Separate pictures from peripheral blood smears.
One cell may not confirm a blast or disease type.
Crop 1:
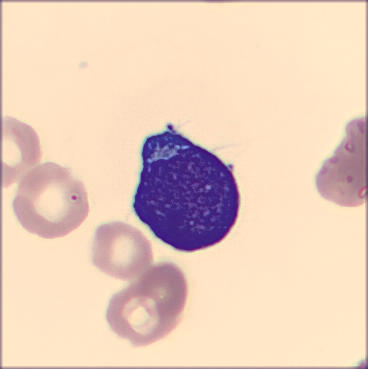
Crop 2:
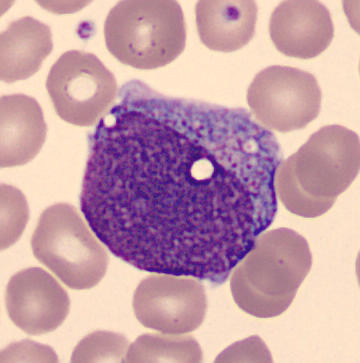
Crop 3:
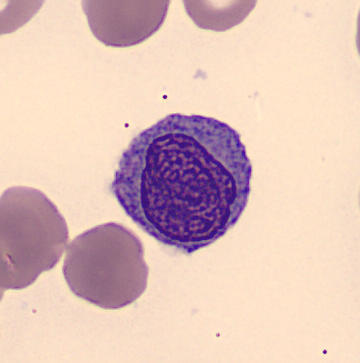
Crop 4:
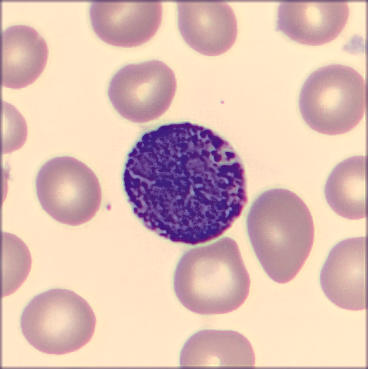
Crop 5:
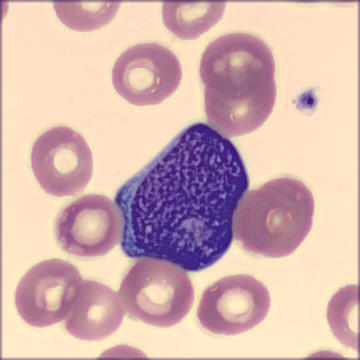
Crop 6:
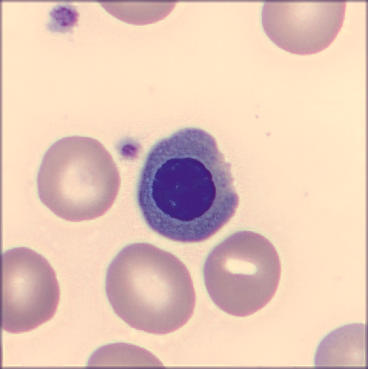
Crop 1: lymphoblast
Crop 2: promyelocyte
Crop 3: monoblast
Crop 4: basophil
Crop 5: undifferentiated blast
Crop 6: erythroblast